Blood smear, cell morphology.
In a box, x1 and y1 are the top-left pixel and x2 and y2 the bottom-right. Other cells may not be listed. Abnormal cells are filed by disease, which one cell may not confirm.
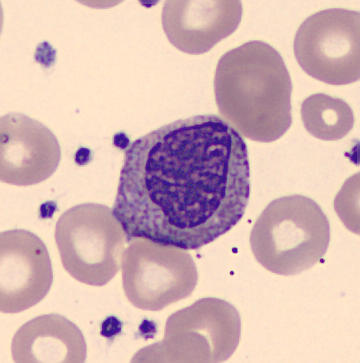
x1=112 y1=113 x2=252 y2=252: myelocyte